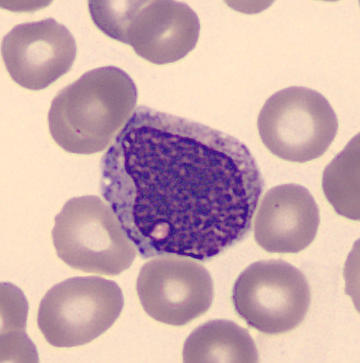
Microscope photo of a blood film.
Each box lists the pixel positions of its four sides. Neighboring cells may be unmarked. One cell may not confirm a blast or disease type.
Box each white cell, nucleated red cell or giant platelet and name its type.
Myelocyte: left=98, top=106, right=263, bottom=261